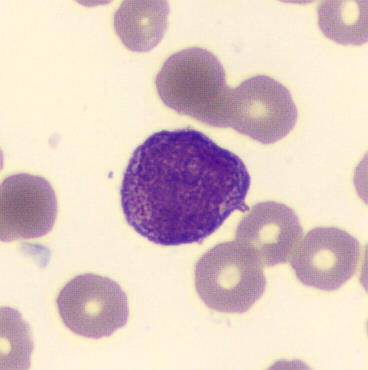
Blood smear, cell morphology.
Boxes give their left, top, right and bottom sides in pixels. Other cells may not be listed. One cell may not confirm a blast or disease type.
Acute promyelocytic leukemia (AML-M3) cell: left=117, top=125, right=251, bottom=248